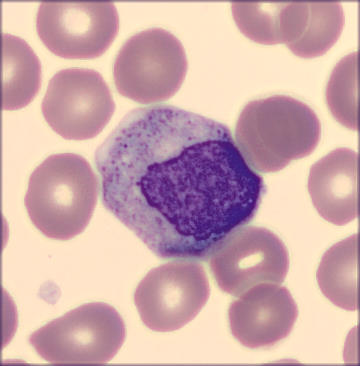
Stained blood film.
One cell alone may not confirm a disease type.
This is a myelocyte.